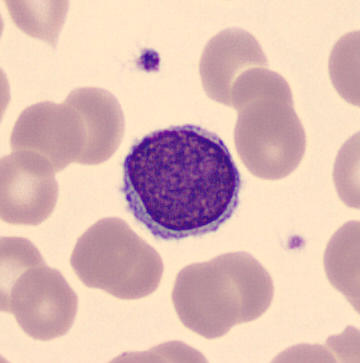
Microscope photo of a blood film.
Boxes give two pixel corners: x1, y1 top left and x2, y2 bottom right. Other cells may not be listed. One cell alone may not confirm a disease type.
x1=120 y1=122 x2=242 y2=241: marginal zone lymphoma cell